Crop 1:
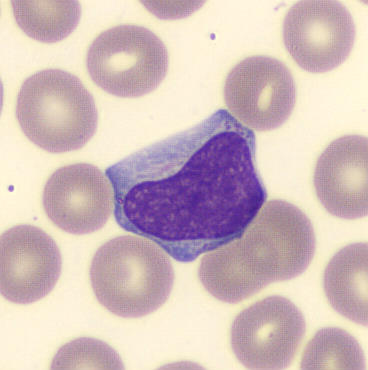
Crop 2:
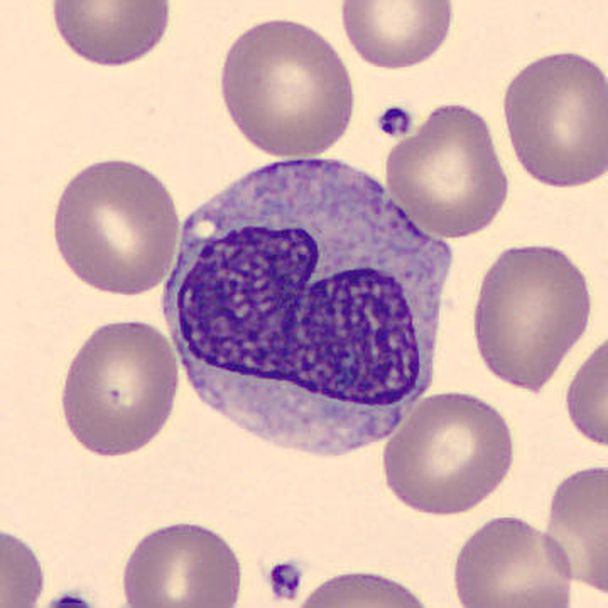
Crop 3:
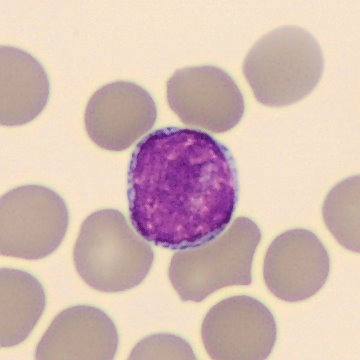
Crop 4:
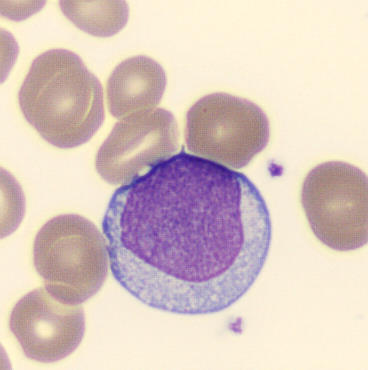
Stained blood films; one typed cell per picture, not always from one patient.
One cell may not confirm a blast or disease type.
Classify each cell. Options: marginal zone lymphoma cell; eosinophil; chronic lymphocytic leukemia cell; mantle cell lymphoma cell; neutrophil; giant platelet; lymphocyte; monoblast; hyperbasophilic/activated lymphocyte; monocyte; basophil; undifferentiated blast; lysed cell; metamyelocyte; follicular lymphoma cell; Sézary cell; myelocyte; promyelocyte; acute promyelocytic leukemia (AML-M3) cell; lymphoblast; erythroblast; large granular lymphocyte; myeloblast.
Crop 1: hyperbasophilic/activated lymphocyte
Crop 2: monocyte
Crop 3: chronic lymphocytic leukemia cell
Crop 4: monoblast